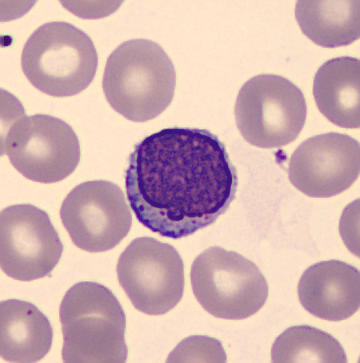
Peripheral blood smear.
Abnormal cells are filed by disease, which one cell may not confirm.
Lymphocyte.